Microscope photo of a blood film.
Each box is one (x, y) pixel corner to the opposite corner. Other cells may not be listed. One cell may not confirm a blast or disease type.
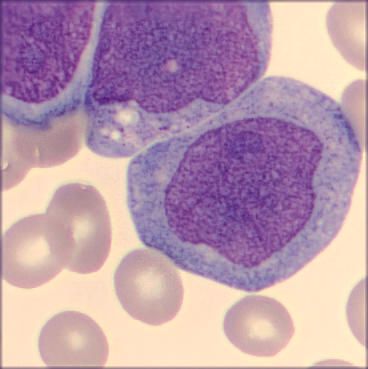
3 cells are marked: monoblast (2) and lysed cell (1).
(0, 0) to (75, 154): lysed cell
(72, 0) to (254, 136): monoblast
(127, 75) to (361, 292): monoblast